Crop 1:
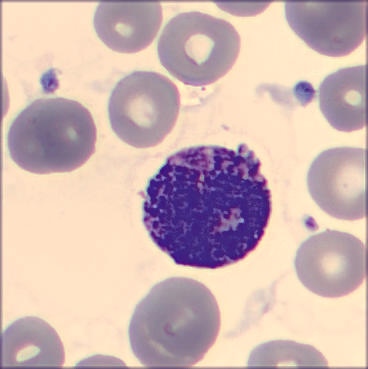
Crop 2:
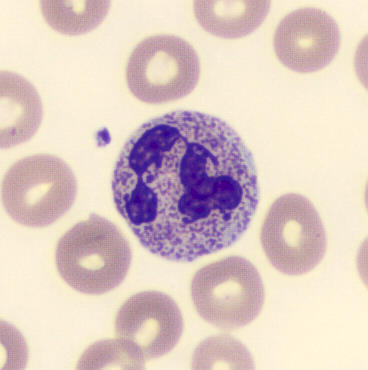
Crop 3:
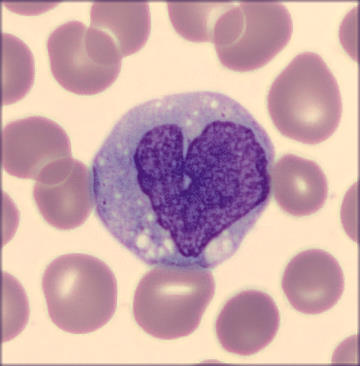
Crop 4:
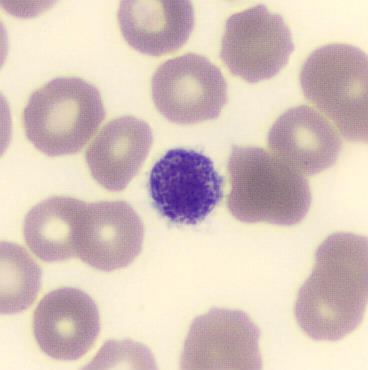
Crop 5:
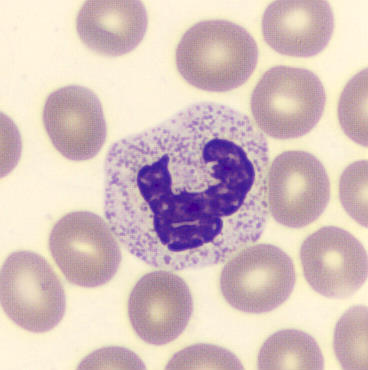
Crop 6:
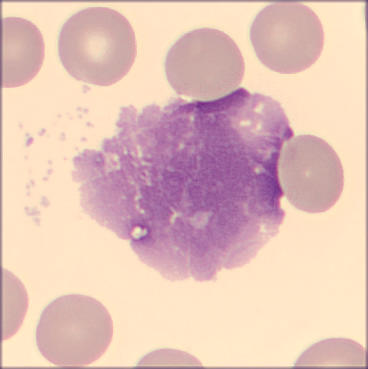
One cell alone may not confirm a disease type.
Cells from blood smears; they may come from different patients.
Crop 1: basophil
Crop 2: neutrophil
Crop 3: monocyte
Crop 4: giant platelet
Crop 5: neutrophil
Crop 6: lysed cell